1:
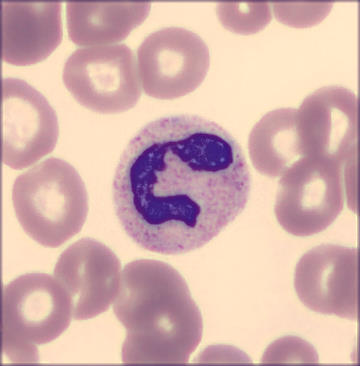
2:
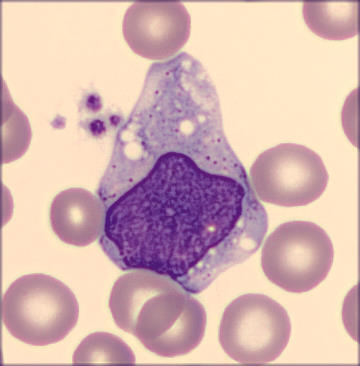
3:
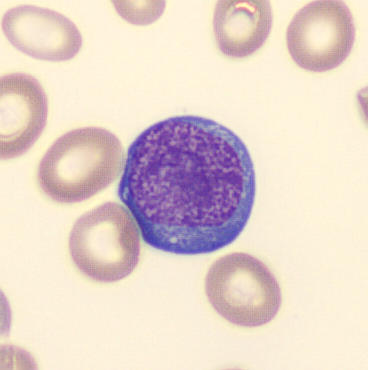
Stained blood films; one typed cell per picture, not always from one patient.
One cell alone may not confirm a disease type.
1: neutrophil
2: monocyte
3: hyperbasophilic/activated lymphocyte